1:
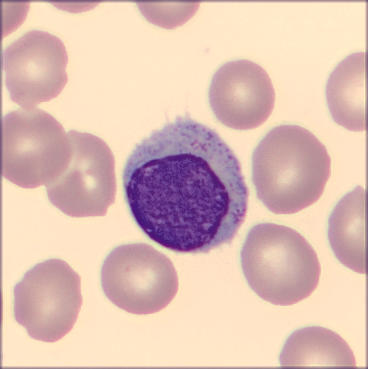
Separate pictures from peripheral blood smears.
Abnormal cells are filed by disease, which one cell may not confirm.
Large granular lymphocyte.
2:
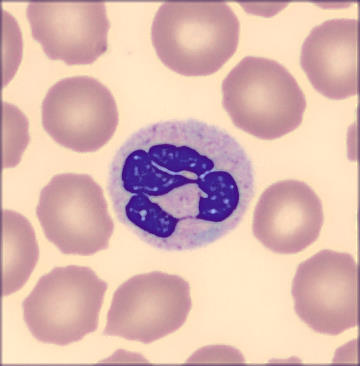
Neutrophil.
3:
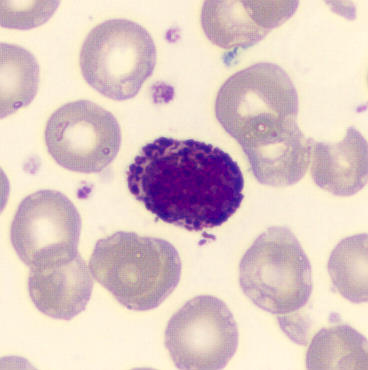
Basophil.
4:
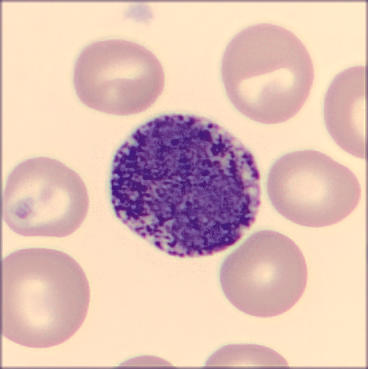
Basophil.